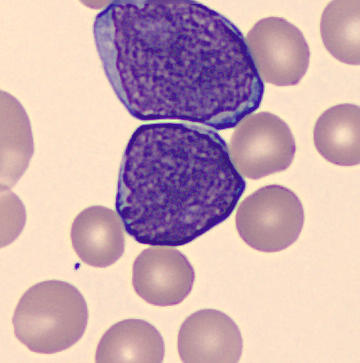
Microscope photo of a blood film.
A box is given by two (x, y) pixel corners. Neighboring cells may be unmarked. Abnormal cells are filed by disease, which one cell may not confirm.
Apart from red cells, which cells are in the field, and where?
Lymphoblast: (90, 0)-(263, 131)
Lymphoblast: (112, 118)-(245, 248)